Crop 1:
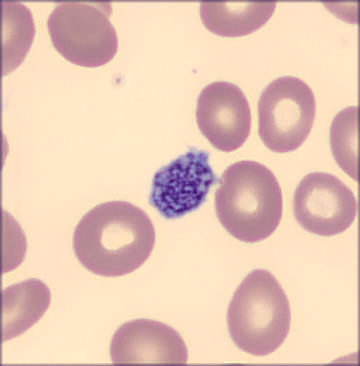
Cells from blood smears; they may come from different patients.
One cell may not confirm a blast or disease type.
Giant platelet.
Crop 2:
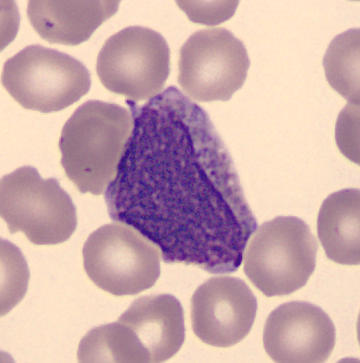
Promyelocyte.
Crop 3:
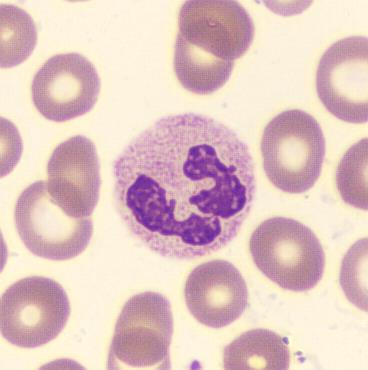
Neutrophil.
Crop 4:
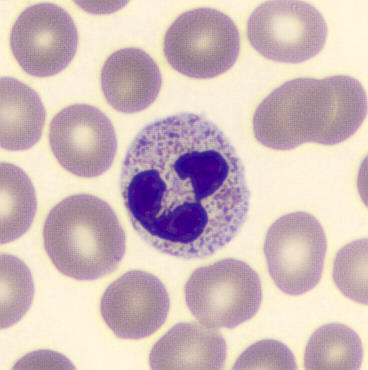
Neutrophil.
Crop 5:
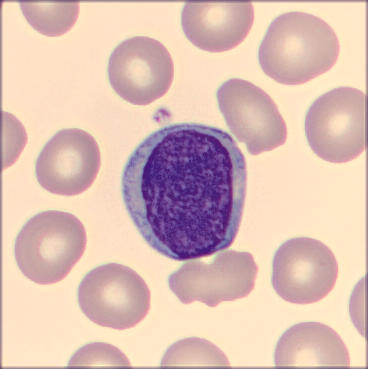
Chronic lymphocytic leukemia cell.
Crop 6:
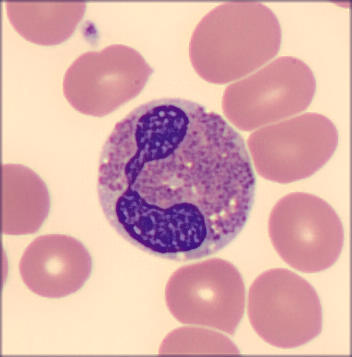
Eosinophil.